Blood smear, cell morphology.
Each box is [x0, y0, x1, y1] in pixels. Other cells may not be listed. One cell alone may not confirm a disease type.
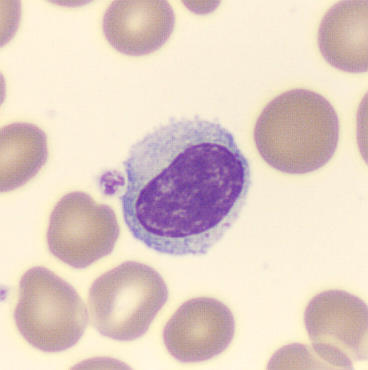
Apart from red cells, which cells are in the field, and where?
Large granular lymphocyte: [121, 116, 252, 260]